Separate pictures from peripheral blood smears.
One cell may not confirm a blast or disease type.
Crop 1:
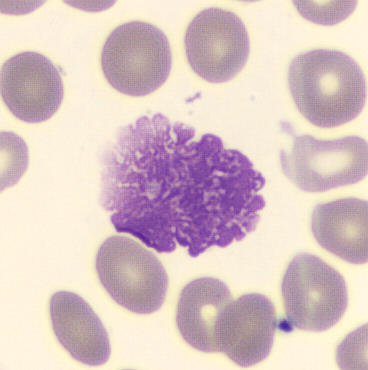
Lysed cell.
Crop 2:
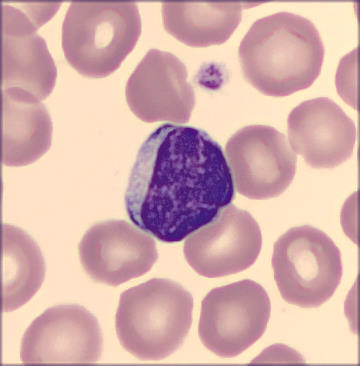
Chronic lymphocytic leukemia cell.